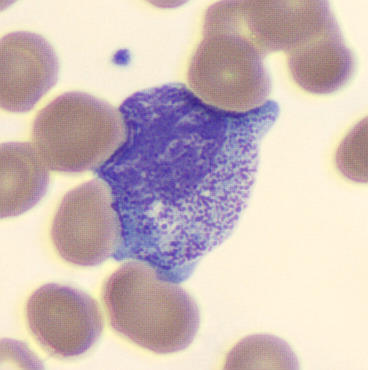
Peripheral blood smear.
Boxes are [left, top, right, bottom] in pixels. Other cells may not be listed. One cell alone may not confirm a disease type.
Promyelocyte: [94, 78, 278, 286]